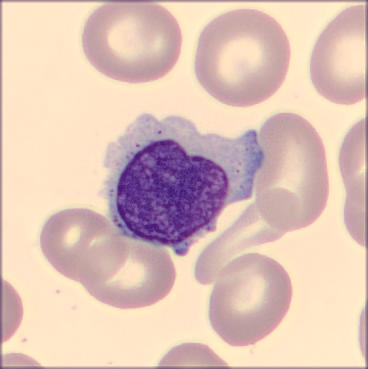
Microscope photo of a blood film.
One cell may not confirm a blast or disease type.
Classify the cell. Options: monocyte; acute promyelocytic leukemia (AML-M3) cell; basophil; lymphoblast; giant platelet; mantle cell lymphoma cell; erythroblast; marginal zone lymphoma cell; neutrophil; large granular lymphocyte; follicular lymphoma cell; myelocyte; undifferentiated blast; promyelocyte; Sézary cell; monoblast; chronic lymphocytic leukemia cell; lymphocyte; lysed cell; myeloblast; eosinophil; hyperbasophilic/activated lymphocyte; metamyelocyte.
Large granular lymphocyte.